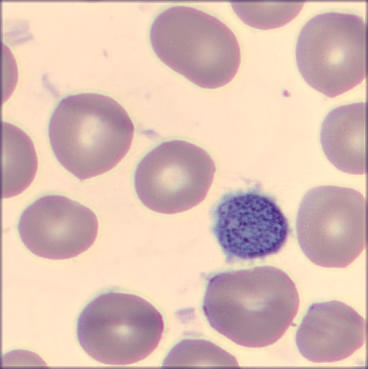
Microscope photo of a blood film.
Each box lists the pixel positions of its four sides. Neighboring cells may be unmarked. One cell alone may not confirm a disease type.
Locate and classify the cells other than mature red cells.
Giant platelet: left=207, top=190, right=289, bottom=261